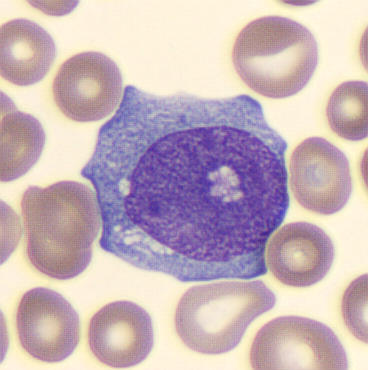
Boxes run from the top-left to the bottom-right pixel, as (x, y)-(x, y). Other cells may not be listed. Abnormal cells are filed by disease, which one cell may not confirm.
Stained blood film.
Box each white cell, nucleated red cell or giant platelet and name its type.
Monoblast: (83, 82)-(295, 284)